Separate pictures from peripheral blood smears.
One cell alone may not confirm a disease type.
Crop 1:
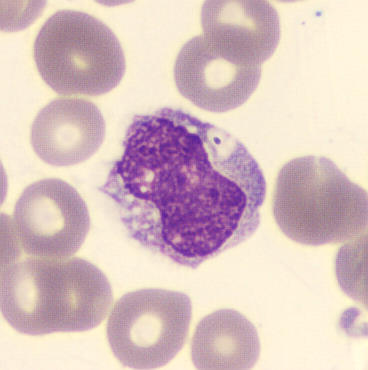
Monocyte.
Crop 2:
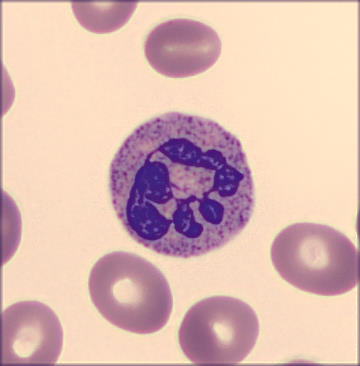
Neutrophil.